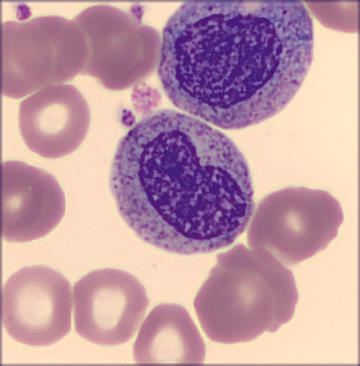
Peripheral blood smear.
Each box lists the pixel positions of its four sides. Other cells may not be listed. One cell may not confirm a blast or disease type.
Metamyelocyte: left=109, top=108, right=254, bottom=255
Metamyelocyte: left=156, top=0, right=315, bottom=132